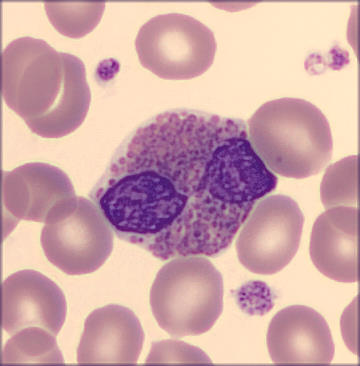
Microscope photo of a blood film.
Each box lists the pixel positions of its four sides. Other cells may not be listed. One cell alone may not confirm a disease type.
Eosinophil: left=92, top=106, right=276, bottom=260